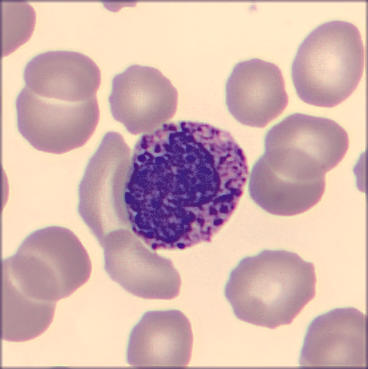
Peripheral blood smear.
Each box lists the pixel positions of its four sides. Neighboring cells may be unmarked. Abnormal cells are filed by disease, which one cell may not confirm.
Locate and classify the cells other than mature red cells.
Basophil: left=115, top=116, right=248, bottom=254